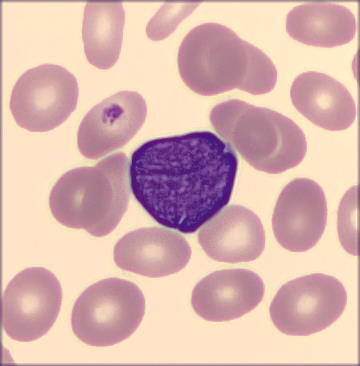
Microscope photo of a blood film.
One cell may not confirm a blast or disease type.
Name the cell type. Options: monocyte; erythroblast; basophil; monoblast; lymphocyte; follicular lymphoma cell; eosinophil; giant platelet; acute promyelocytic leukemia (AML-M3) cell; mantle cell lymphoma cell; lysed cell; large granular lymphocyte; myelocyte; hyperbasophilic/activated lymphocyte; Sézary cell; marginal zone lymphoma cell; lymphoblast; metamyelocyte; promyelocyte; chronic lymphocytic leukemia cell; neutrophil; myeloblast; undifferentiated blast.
Lymphoblast.